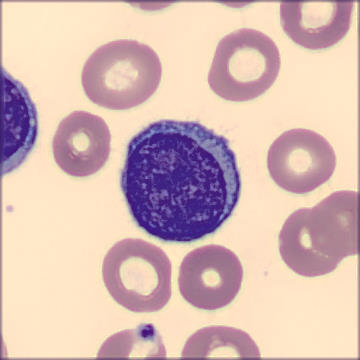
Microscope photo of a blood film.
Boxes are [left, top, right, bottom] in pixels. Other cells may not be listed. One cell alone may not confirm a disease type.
Mantle cell lymphoma cell: [118, 117, 243, 243]